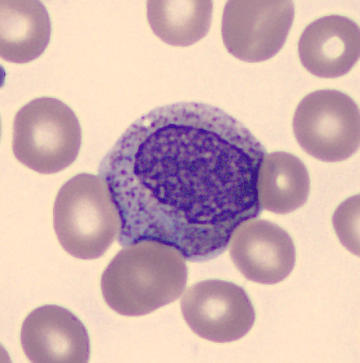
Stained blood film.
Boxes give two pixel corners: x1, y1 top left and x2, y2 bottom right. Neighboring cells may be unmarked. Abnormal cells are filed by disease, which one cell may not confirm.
x1=100 y1=99 x2=268 y2=263: myelocyte